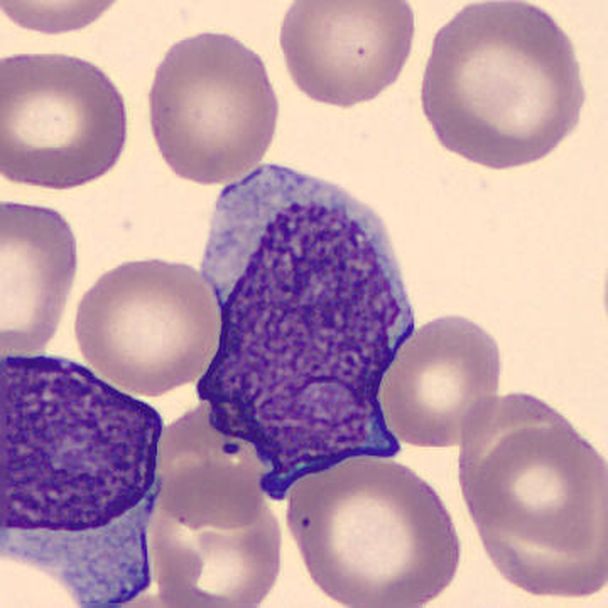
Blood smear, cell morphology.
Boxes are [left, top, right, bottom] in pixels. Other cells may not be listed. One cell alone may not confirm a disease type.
[0, 332, 205, 580]: monocyte
[188, 159, 419, 497]: myeloblast